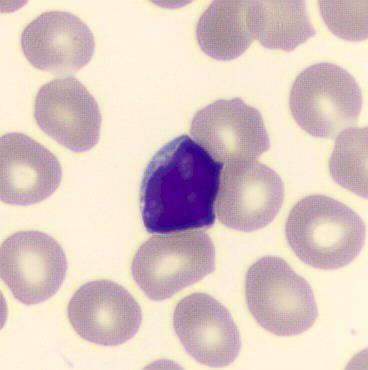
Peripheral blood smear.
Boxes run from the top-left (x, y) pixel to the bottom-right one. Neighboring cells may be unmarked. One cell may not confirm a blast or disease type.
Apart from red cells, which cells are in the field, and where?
Chronic lymphocytic leukemia cell: (136, 132) to (224, 234)